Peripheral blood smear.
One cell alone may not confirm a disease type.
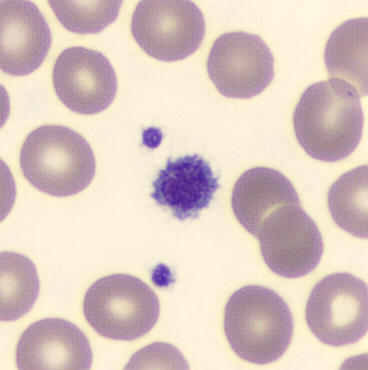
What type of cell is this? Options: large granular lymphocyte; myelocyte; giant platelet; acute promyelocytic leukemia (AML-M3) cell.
This is a giant platelet.